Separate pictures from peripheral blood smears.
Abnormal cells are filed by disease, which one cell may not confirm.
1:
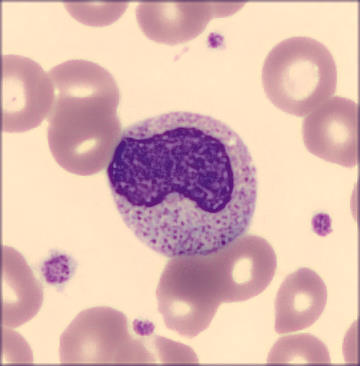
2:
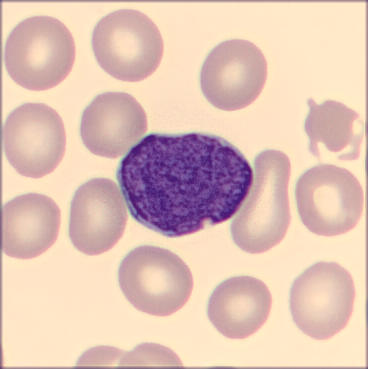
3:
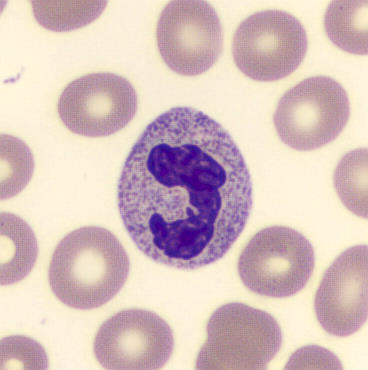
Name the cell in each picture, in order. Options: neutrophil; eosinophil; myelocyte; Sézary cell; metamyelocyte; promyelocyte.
1: metamyelocyte
2: Sézary cell
3: neutrophil